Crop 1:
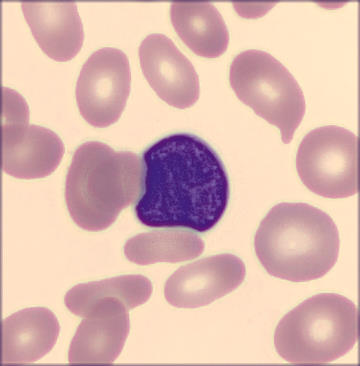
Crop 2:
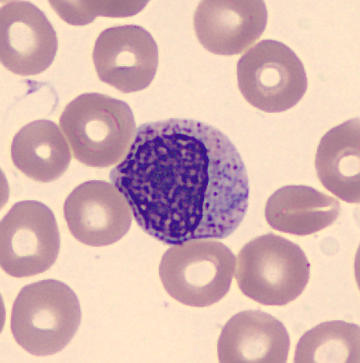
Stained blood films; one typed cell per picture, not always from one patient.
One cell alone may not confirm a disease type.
Crop 1: lymphoblast
Crop 2: myelocyte